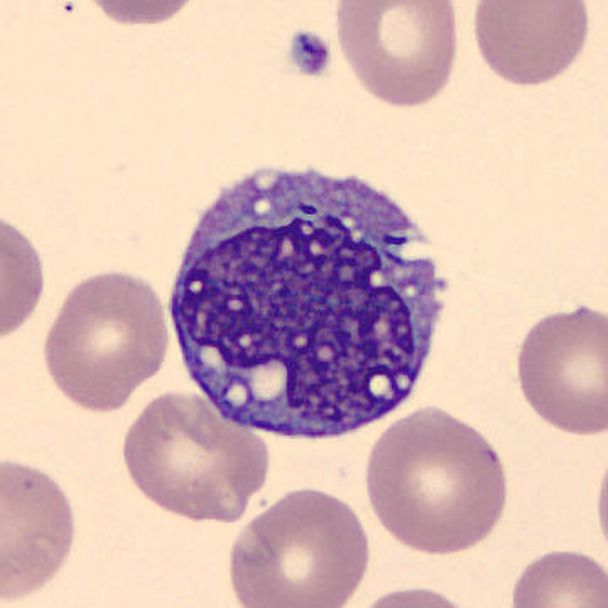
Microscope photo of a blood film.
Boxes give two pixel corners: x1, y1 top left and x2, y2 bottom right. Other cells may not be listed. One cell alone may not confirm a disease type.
x1=170 y1=163 x2=448 y2=442: monoblast